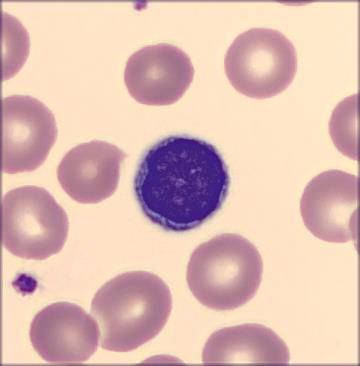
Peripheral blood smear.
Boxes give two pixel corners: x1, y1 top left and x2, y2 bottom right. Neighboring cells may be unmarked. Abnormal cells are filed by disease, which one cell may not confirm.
Lymphocyte: x1=131 y1=132 x2=230 y2=233